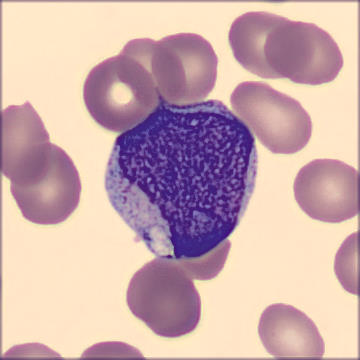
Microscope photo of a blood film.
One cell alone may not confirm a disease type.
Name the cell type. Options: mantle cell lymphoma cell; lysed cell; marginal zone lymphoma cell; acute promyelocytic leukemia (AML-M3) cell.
Acute promyelocytic leukemia (AML-M3) cell.